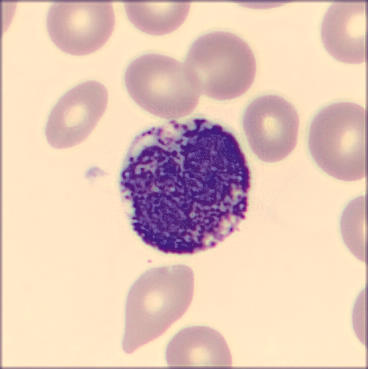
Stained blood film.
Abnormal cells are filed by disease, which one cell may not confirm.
Classified as a basophil.